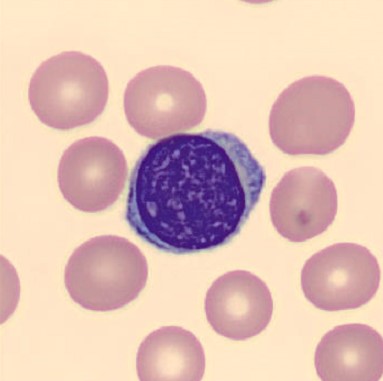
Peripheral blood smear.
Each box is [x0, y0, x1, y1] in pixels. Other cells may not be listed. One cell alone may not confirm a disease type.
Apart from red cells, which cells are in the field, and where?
Lymphocyte: [123, 130, 264, 260]